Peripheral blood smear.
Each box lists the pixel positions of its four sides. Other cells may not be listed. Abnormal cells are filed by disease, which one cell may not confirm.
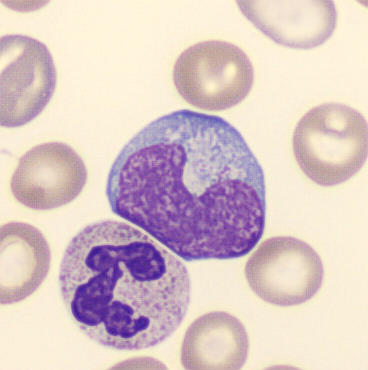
left=54, top=224, right=180, bottom=349: neutrophil
left=104, top=105, right=270, bottom=263: hyperbasophilic/activated lymphocyte